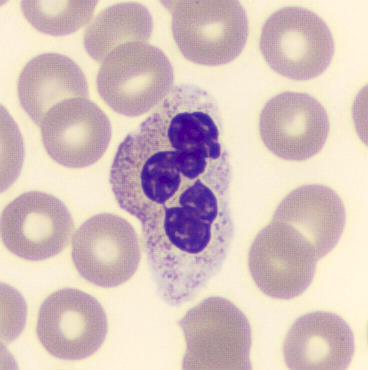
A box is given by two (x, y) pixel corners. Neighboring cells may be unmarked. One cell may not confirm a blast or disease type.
Peripheral blood smear.
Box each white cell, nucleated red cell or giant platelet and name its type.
Neutrophil: (111, 80)-(236, 309)